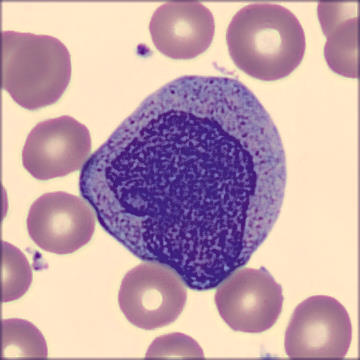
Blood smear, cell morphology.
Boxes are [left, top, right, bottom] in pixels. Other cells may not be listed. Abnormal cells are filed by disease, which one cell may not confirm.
Acute promyelocytic leukemia (AML-M3) cell: [81, 72, 285, 291]